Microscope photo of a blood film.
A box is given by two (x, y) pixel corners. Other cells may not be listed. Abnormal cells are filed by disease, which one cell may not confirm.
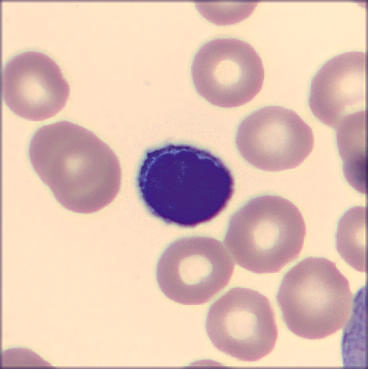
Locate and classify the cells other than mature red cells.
Chronic lymphocytic leukemia cell: (134, 139)-(234, 227)
Chronic lymphocytic leukemia cell: (338, 275)-(367, 366)